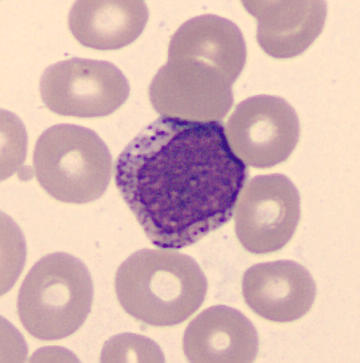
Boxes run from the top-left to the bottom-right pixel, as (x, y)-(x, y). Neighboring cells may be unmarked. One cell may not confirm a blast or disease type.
Stained blood film.
Myelocyte: (112, 114)-(248, 250)